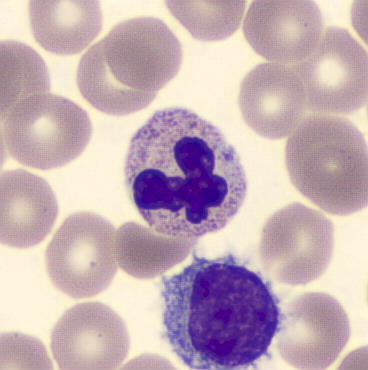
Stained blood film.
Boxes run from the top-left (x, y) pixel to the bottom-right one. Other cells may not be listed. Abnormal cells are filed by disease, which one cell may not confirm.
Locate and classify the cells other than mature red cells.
Neutrophil: (123, 105) to (249, 239)
Lymphocyte: (159, 251) to (284, 369)